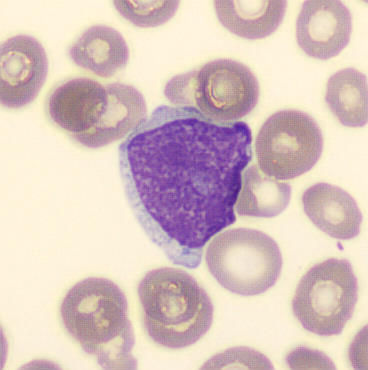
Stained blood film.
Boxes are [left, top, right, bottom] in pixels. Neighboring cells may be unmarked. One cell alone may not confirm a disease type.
Undifferentiated blast: [115, 102, 256, 269]